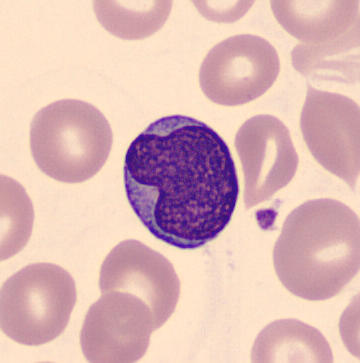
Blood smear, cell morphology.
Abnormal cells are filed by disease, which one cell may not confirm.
Marginal zone lymphoma cell.